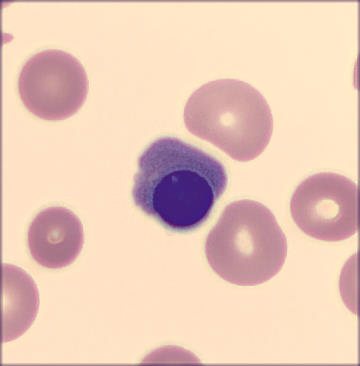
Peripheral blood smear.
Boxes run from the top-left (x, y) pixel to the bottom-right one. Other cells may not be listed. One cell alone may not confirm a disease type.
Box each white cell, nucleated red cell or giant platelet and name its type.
Erythroblast: (131, 135) to (226, 231)